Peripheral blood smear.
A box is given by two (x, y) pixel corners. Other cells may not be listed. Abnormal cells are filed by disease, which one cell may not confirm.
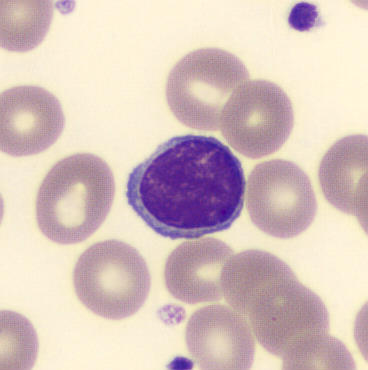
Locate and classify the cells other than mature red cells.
Lymphocyte: (126, 134)-(245, 241)